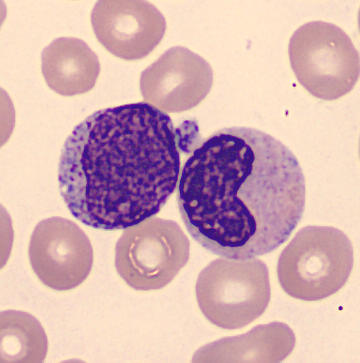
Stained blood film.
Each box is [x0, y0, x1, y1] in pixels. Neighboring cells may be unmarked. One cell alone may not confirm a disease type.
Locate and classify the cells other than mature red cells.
Myelocyte: [55, 99, 181, 232]
Metamyelocyte: [181, 117, 321, 261]